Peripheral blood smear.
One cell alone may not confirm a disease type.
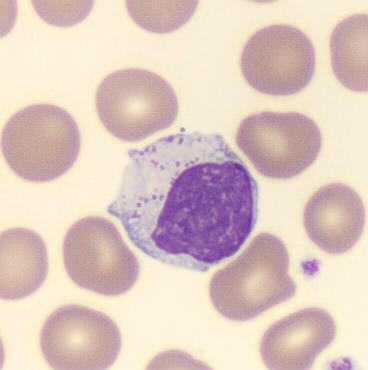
Large granular lymphocyte.